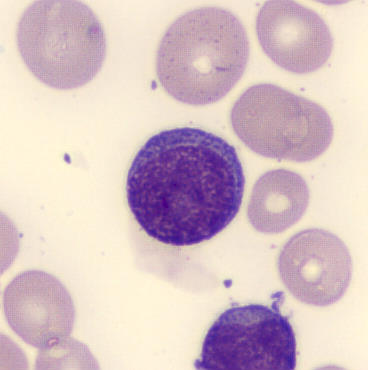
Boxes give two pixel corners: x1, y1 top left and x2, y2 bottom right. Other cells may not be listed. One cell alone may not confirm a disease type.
Peripheral blood smear.
x1=124 y1=120 x2=245 y2=284: lymphoblast